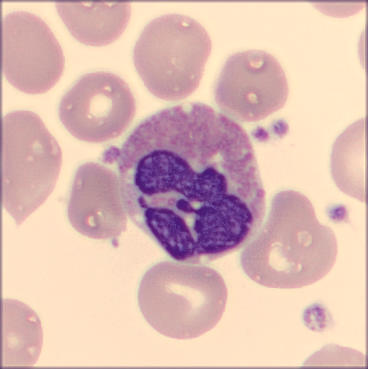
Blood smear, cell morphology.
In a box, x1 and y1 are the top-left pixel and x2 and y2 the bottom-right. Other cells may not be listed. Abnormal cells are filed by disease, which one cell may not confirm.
x1=116 y1=102 x2=266 y2=263: eosinophil